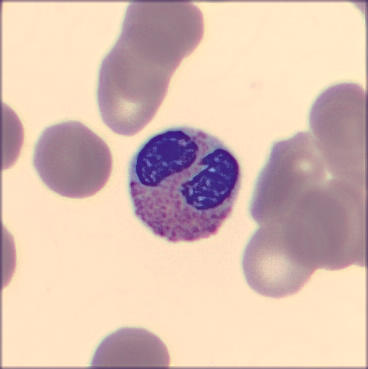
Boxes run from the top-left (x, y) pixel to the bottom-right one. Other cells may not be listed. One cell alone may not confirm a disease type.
Blood smear, cell morphology.
Eosinophil: (127, 123) to (242, 243)